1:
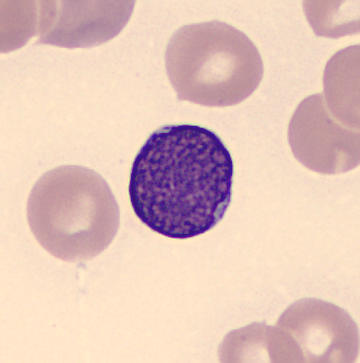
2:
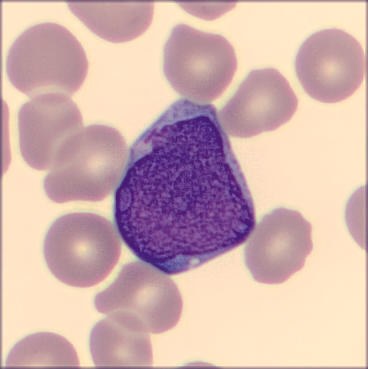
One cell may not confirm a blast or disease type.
Stained blood films; one typed cell per picture, not always from one patient.
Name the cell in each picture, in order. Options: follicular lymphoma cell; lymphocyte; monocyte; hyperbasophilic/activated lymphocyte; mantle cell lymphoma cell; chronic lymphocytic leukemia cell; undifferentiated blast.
1: lymphocyte
2: undifferentiated blast